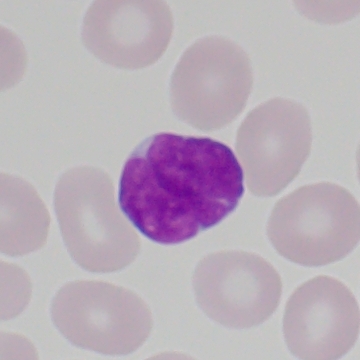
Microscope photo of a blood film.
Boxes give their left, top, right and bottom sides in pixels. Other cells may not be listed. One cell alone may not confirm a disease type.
Follicular lymphoma cell: left=109, top=124, right=251, bottom=248